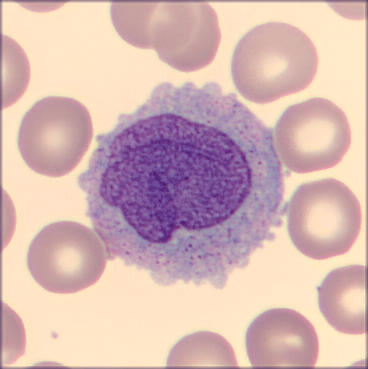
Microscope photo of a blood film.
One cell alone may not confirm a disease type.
Classified as a monocyte.